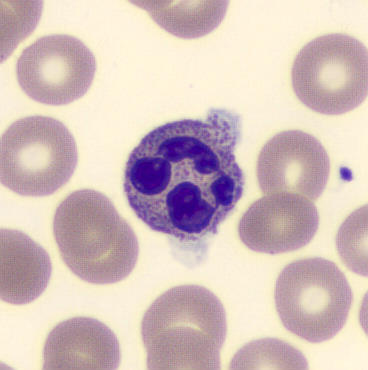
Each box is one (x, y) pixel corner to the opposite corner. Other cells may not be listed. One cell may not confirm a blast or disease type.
Blood smear, cell morphology.
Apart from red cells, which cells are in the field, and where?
Neutrophil: (120, 109) to (247, 267)